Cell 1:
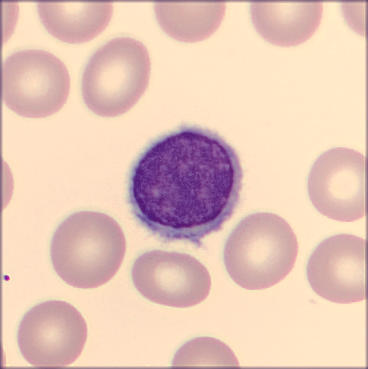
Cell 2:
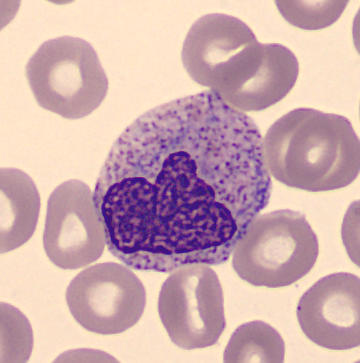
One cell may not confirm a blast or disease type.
Stained blood films; one typed cell per picture, not always from one patient.
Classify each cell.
Cell 1: marginal zone lymphoma cell
Cell 2: metamyelocyte